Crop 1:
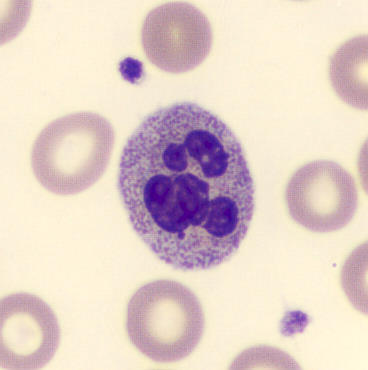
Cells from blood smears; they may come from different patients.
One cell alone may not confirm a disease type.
Neutrophil.
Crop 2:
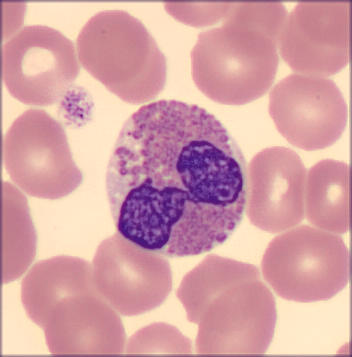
Eosinophil.
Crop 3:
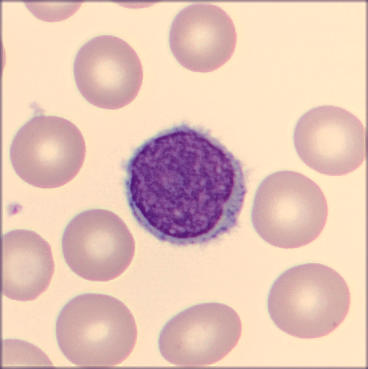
Marginal zone lymphoma cell.
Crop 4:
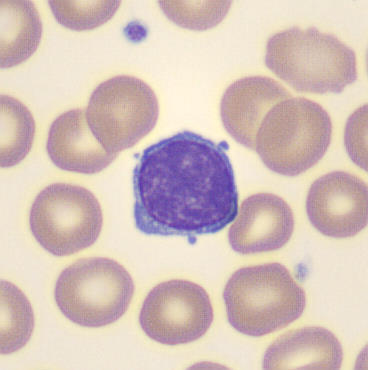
Chronic lymphocytic leukemia cell.